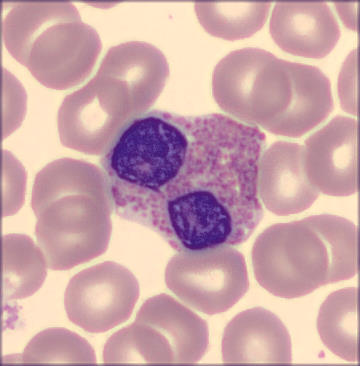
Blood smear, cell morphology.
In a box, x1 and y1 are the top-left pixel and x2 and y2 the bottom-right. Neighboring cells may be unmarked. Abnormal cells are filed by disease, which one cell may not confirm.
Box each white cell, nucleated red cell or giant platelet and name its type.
Eosinophil: x1=101 y1=106 x2=265 y2=253